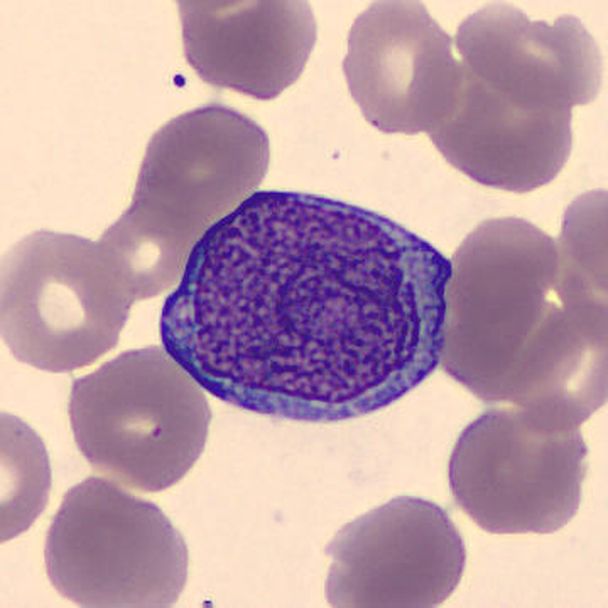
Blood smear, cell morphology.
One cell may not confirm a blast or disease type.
Cell type: myeloblast.